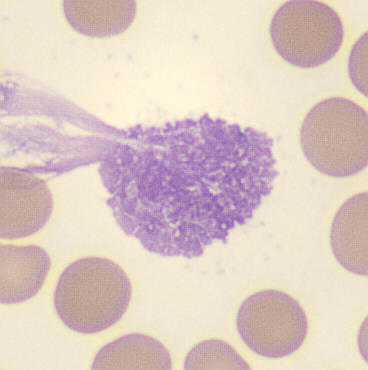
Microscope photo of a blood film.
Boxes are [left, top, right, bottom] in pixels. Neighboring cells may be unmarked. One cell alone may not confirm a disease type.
[99, 106, 280, 261]: lysed cell